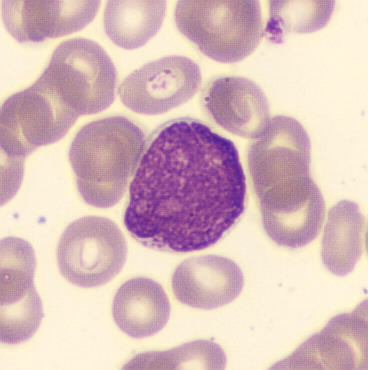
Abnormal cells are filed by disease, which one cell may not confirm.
Stained blood film.
This is a lymphoblast.